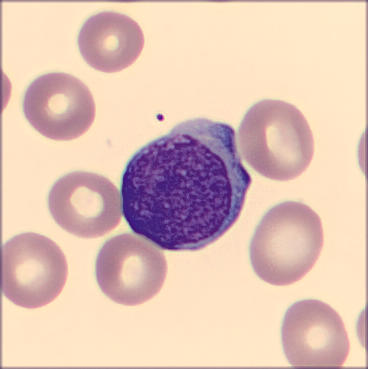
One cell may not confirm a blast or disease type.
Stained blood film.
Myeloblast.